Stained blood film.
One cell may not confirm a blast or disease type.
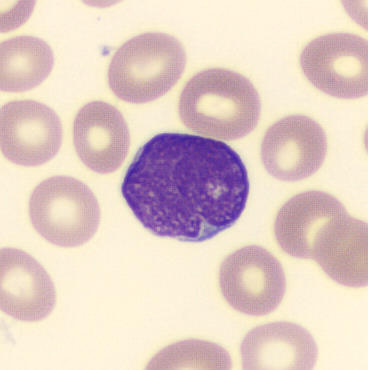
The cell is a mantle cell lymphoma cell.